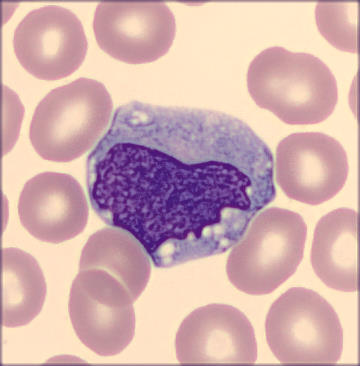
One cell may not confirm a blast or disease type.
Peripheral blood smear.
Classified as a monocyte.